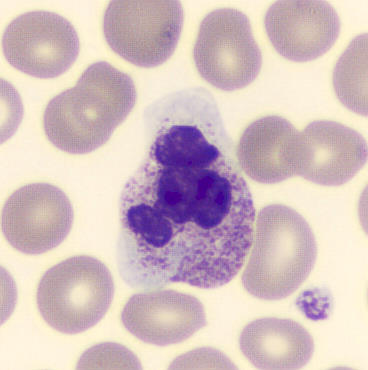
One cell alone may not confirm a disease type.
Peripheral blood smear.
Neutrophil.